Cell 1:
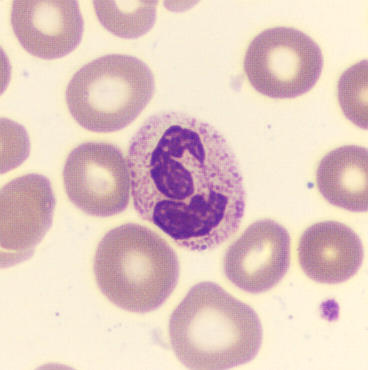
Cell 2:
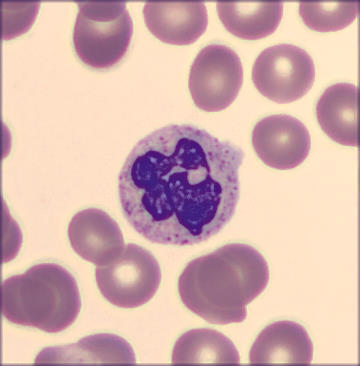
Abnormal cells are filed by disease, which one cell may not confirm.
Cells from blood smears; they may come from different patients.
Cell 1: neutrophil
Cell 2: neutrophil